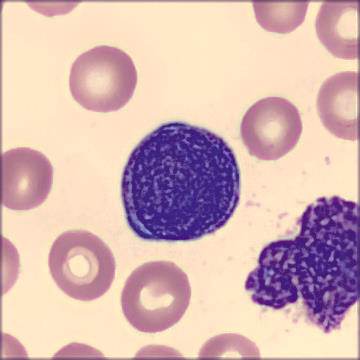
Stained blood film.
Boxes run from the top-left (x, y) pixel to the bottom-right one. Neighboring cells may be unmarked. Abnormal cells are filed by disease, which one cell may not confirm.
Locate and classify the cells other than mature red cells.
Acute promyelocytic leukemia (AML-M3) cell: (119, 119) to (243, 244)
Lysed cell: (263, 181) to (360, 337)